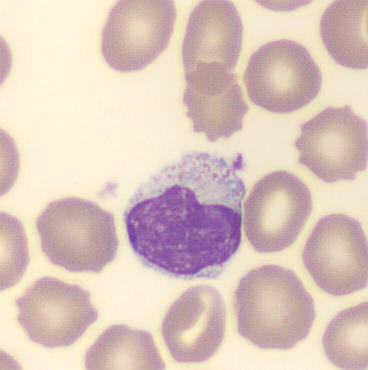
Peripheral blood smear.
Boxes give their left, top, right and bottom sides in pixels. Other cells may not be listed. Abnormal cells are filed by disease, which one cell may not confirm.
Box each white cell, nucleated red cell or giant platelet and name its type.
Large granular lymphocyte: left=122, top=148, right=247, bottom=282